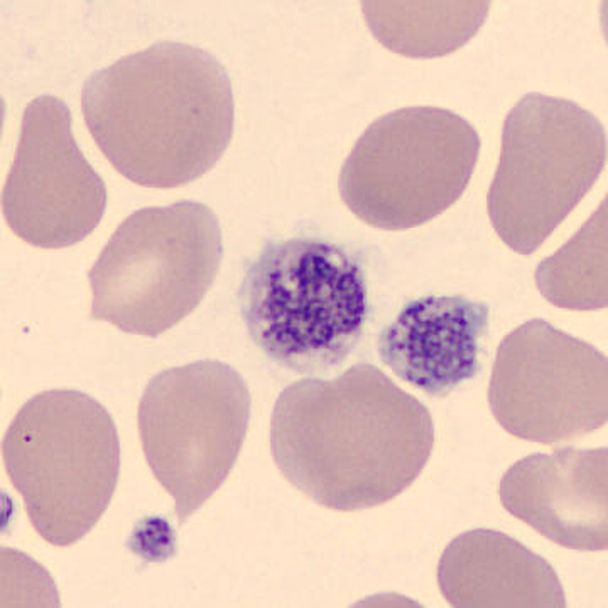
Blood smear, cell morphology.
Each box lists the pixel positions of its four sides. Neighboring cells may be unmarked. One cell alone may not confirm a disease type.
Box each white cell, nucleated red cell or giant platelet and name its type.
Giant platelet: left=240, top=234, right=369, bottom=373